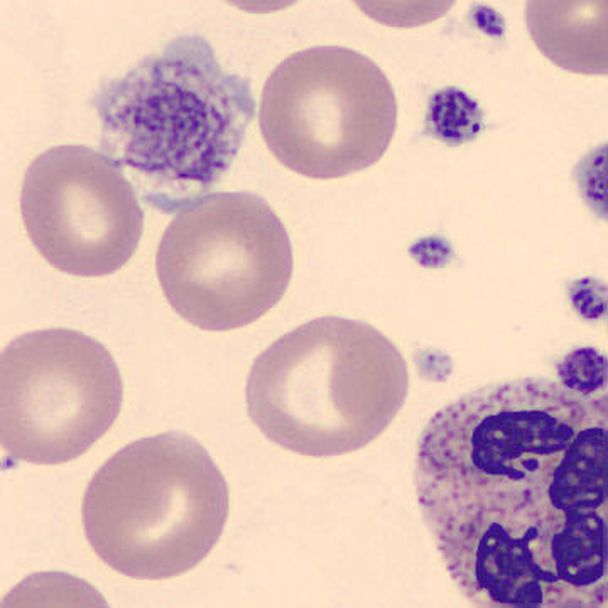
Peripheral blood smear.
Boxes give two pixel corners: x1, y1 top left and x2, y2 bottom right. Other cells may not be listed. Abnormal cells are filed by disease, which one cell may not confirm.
Giant platelet: x1=90 y1=35 x2=252 y2=212
Neutrophil: x1=409 y1=367 x2=607 y2=606